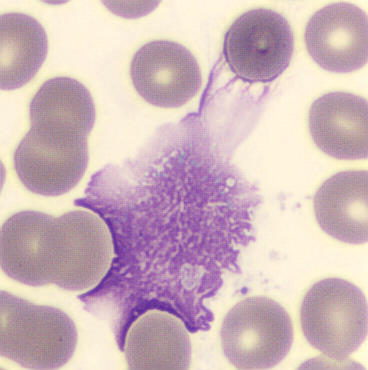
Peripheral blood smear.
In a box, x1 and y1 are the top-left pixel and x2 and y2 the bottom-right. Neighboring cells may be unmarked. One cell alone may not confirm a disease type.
x1=79 y1=120 x2=260 y2=342: lysed cell